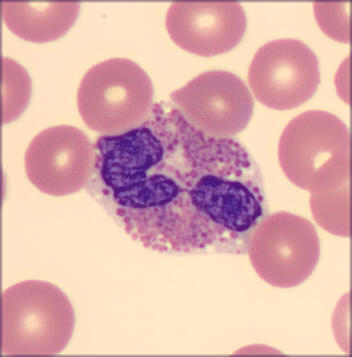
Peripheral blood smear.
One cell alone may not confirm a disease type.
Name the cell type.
This is an eosinophil.